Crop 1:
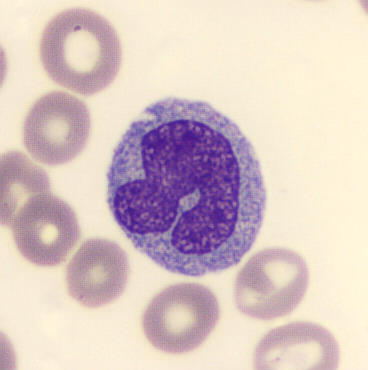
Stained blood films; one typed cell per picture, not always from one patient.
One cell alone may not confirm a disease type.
Monocyte.
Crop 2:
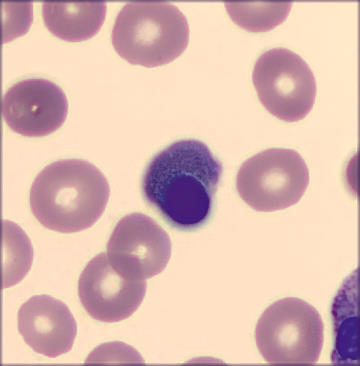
Erythroblast.
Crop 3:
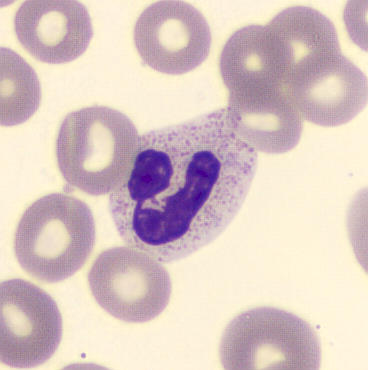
Neutrophil.
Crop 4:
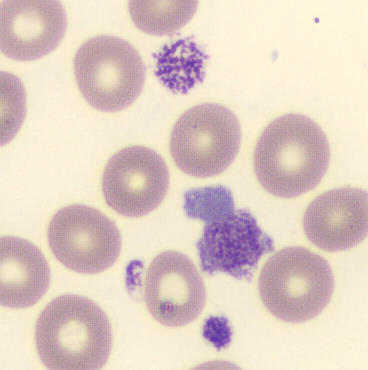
Giant platelet.